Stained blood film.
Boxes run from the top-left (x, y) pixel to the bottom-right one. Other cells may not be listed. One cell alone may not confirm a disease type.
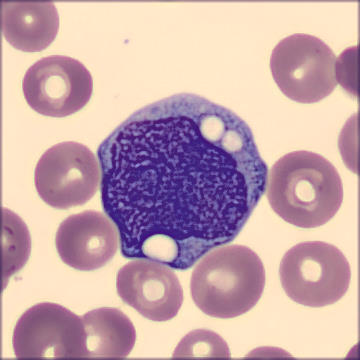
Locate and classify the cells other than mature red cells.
Acute promyelocytic leukemia (AML-M3) cell: (95, 92) to (269, 271)